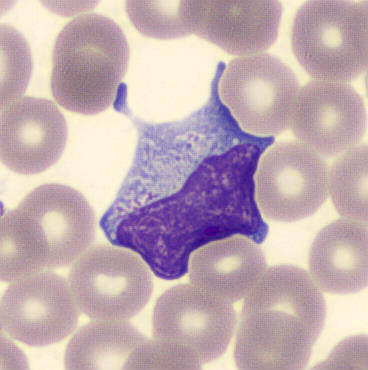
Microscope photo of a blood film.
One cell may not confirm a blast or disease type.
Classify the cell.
Hyperbasophilic/activated lymphocyte.